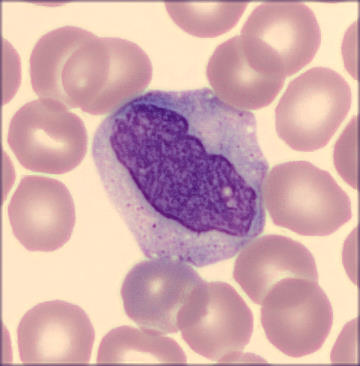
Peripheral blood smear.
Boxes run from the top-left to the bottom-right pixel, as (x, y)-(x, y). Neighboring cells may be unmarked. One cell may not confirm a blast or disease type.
Monocyte: (89, 86)-(270, 269)